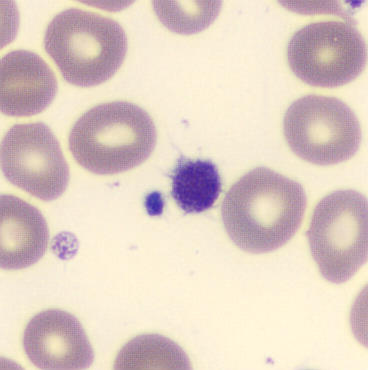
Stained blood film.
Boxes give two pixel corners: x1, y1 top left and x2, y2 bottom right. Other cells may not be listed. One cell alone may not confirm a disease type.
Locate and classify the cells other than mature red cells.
Giant platelet: x1=168 y1=156 x2=223 y2=216